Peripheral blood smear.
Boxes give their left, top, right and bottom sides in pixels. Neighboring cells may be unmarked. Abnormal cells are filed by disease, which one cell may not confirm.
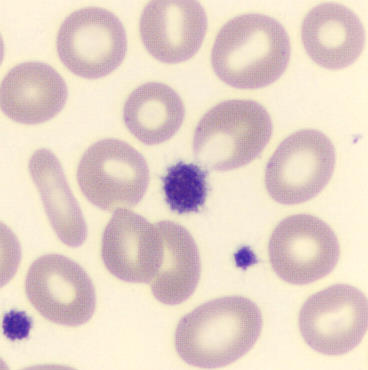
left=149, top=152, right=214, bottom=222: giant platelet